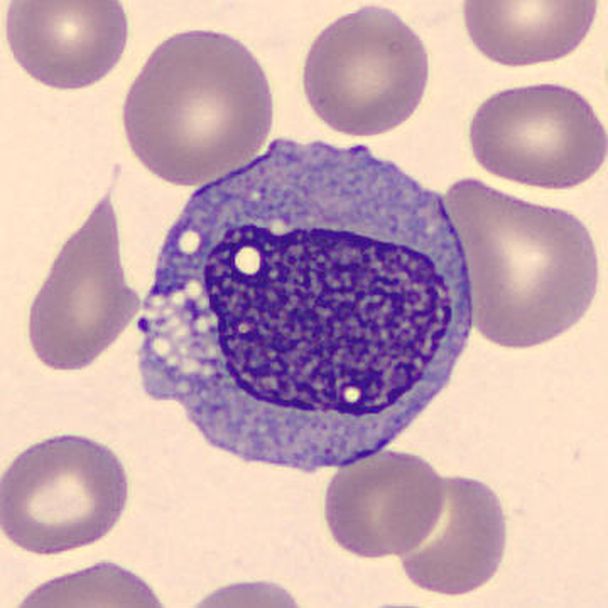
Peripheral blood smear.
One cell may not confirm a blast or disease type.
This is a monocyte.